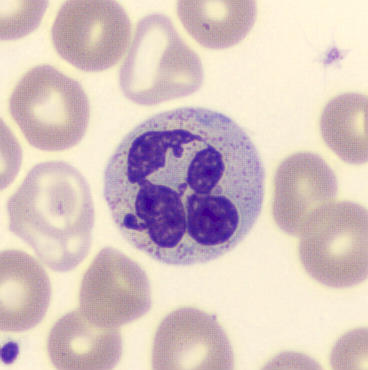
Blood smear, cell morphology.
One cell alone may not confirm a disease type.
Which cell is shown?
This is a neutrophil.